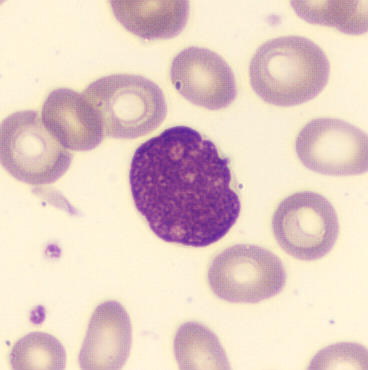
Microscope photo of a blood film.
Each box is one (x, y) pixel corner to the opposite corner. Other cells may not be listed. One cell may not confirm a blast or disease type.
Lymphoblast: (126, 123) to (243, 249)